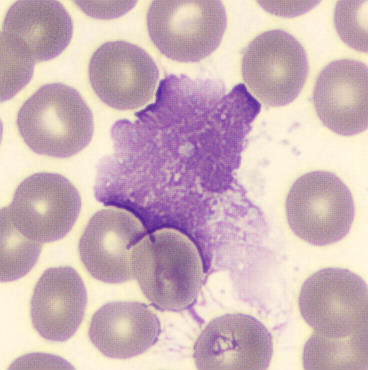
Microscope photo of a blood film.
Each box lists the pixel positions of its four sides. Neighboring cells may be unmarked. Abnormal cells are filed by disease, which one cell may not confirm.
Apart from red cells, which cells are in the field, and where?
Lysed cell: left=94, top=72, right=261, bottom=291